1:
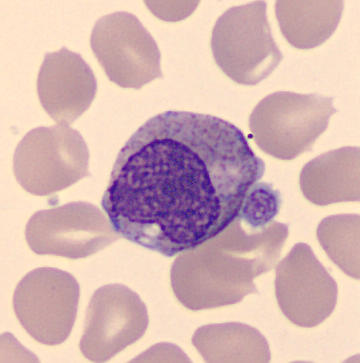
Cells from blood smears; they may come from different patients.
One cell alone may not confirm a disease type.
Myelocyte.
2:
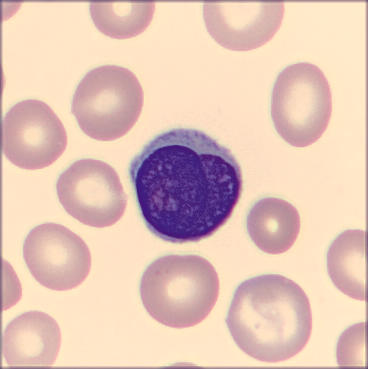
Sézary cell.